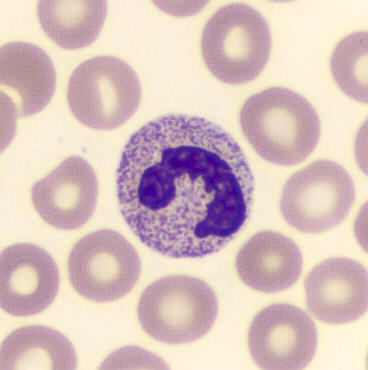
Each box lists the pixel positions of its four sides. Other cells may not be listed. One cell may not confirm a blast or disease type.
Stained blood film.
Neutrophil: left=114, top=109, right=256, bottom=260